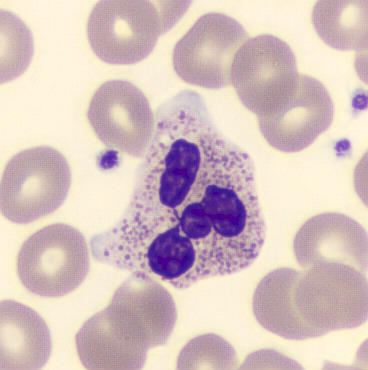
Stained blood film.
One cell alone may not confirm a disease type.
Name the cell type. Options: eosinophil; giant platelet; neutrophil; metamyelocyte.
Neutrophil.